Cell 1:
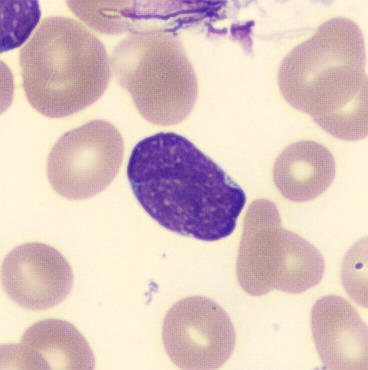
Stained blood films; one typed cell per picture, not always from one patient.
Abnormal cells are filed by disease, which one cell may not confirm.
Mantle cell lymphoma cell.
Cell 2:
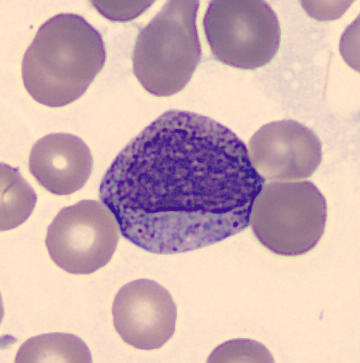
Myelocyte.